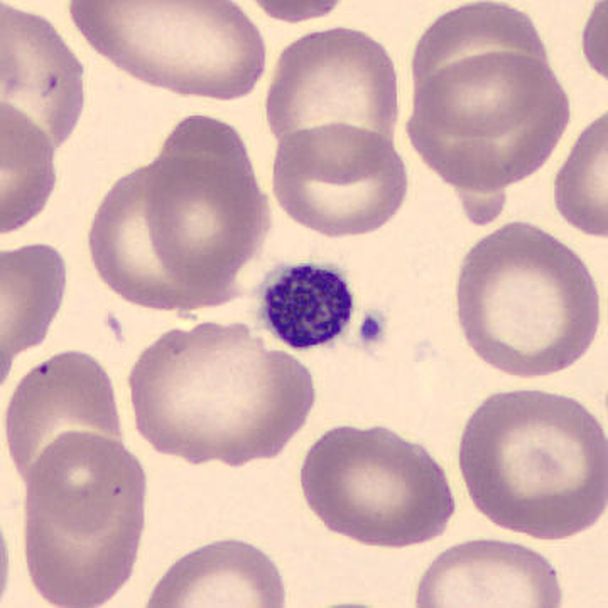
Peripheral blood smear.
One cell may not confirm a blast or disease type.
The cell is a giant platelet.